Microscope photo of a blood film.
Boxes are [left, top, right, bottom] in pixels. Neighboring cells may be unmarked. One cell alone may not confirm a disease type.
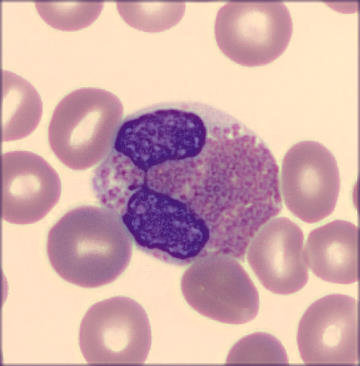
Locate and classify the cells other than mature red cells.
Eosinophil: [91, 99, 281, 270]